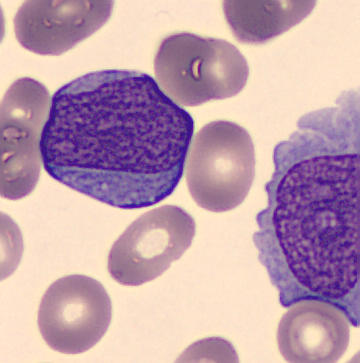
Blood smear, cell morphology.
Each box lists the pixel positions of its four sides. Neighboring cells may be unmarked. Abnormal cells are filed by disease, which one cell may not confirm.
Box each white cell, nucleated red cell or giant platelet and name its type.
Myeloblast: left=36, top=65, right=196, bottom=210
Myeloblast: left=247, top=79, right=346, bottom=346